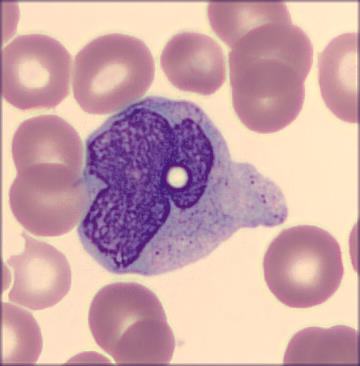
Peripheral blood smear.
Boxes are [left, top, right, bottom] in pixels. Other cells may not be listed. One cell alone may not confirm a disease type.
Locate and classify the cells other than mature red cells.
Monocyte: [75, 94, 269, 276]